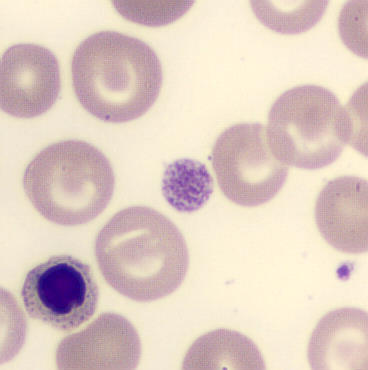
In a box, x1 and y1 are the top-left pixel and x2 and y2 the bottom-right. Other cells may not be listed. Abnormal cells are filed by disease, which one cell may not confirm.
Peripheral blood smear.
Giant platelet: x1=136 y1=145 x2=218 y2=221